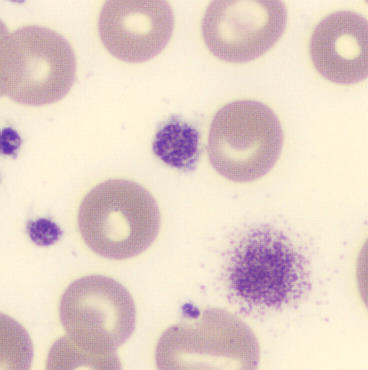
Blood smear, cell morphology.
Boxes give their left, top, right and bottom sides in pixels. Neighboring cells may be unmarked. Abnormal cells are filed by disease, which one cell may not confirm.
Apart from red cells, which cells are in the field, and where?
Giant platelet: left=222, top=218, right=309, bottom=320